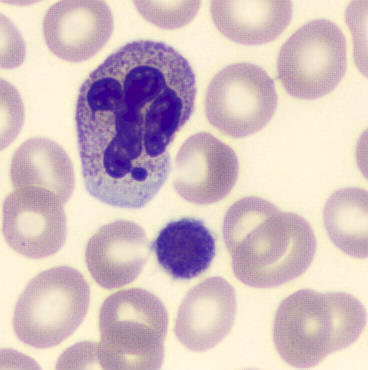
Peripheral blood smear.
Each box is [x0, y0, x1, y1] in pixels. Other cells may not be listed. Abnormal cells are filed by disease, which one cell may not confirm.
[78, 27, 177, 198]: neutrophil
[150, 214, 217, 279]: giant platelet